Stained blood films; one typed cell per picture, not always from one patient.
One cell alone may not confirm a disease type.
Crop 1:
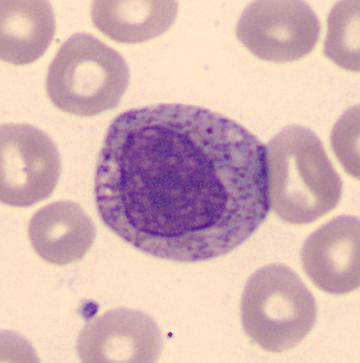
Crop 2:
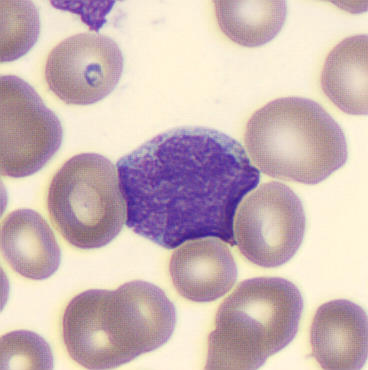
Crop 1: myelocyte
Crop 2: myeloblast